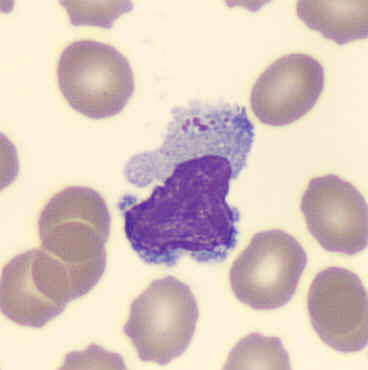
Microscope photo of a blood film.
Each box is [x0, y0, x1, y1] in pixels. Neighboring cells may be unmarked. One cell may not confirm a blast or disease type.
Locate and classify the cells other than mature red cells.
Large granular lymphocyte: [117, 103, 259, 271]